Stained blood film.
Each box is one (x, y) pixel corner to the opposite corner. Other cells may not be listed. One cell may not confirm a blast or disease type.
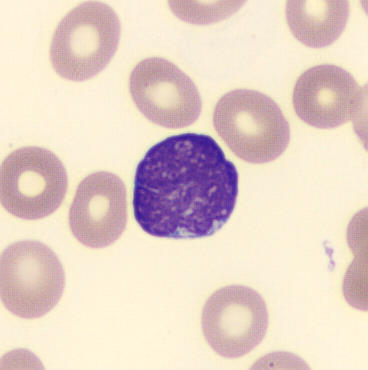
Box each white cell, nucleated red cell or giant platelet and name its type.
Mantle cell lymphoma cell: (129, 130) to (241, 243)